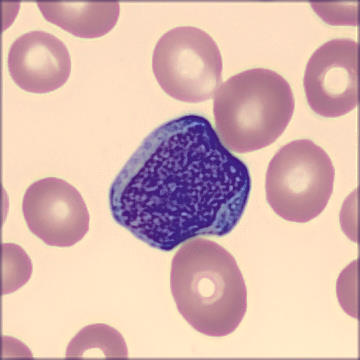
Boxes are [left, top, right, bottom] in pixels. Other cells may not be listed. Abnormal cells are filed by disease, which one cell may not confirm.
Microscope photo of a blood film.
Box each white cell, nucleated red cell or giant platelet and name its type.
Undifferentiated blast: [107, 114, 252, 254]